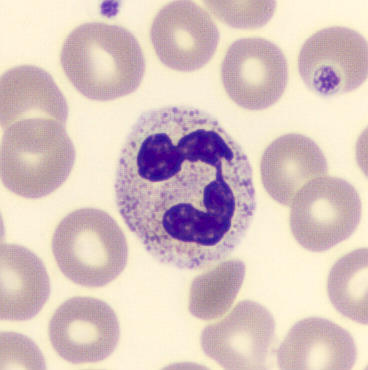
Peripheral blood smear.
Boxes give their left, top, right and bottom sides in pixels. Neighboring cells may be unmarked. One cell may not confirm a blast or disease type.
Neutrophil: left=113, top=104, right=258, bottom=271